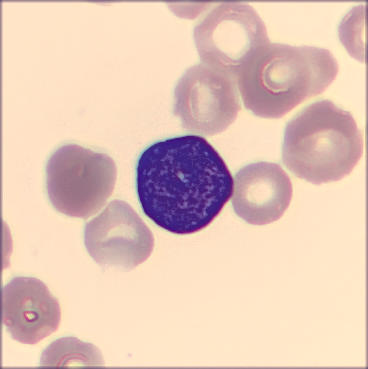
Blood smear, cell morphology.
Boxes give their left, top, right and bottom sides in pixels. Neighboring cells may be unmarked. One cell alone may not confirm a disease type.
left=133, top=133, right=232, bottom=235: lymphoblast